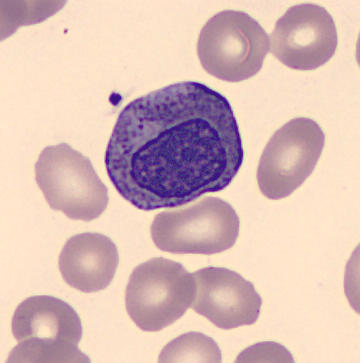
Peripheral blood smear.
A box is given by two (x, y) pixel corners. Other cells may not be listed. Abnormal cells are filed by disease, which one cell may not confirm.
Myelocyte: (102, 79)-(244, 213)